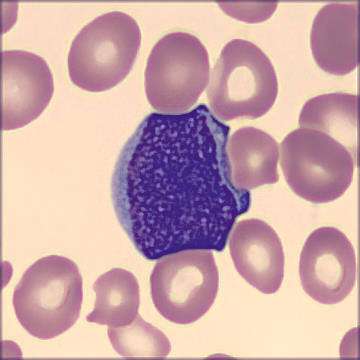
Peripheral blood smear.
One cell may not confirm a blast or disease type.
This is an undifferentiated blast.